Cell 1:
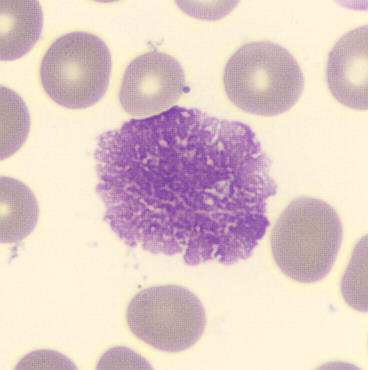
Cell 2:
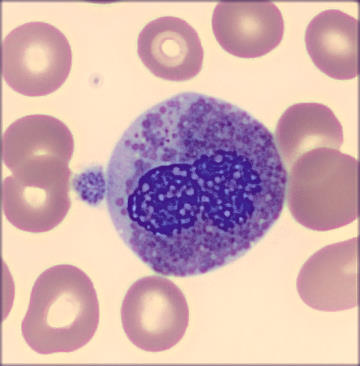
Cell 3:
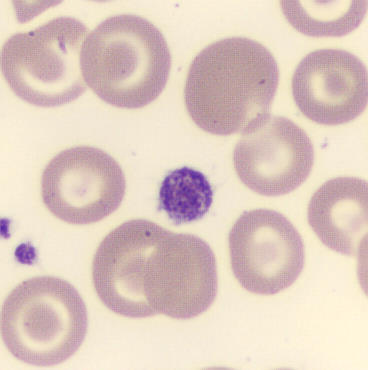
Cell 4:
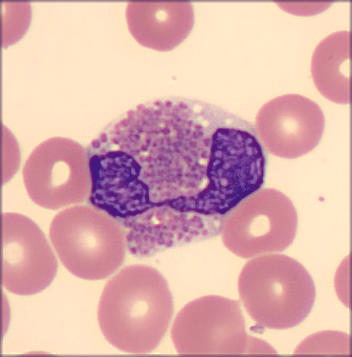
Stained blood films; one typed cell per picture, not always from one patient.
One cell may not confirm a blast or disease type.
Cell 1: lysed cell
Cell 2: eosinophil
Cell 3: giant platelet
Cell 4: eosinophil